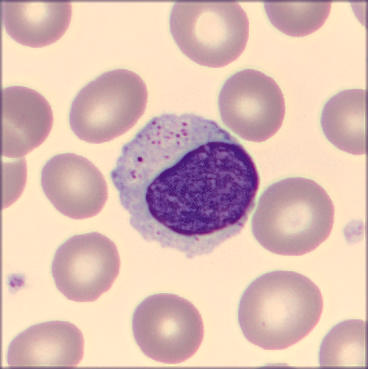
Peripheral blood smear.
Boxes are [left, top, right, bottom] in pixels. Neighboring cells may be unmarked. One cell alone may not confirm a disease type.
[111, 109, 259, 257]: large granular lymphocyte